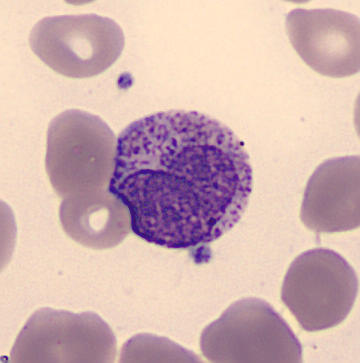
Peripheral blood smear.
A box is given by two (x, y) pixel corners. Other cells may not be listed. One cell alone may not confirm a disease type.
(107, 104)-(255, 251): metamyelocyte